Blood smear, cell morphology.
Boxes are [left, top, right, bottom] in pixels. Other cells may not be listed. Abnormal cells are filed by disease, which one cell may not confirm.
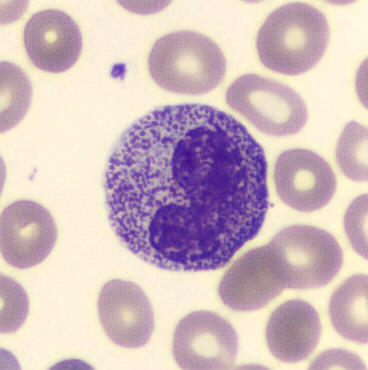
Metamyelocyte: [26, 357, 113, 369]
Metamyelocyte: [97, 99, 273, 275]